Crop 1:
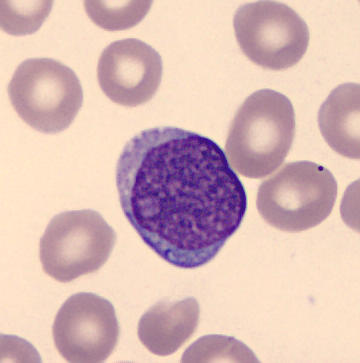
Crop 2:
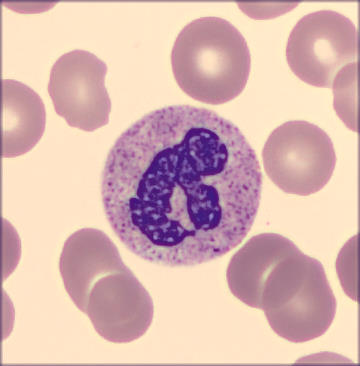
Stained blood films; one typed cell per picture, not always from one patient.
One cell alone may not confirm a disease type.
Crop 1: lymphoblast
Crop 2: neutrophil